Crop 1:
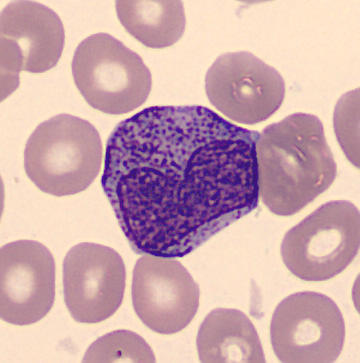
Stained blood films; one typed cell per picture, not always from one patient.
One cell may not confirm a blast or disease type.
Myelocyte.
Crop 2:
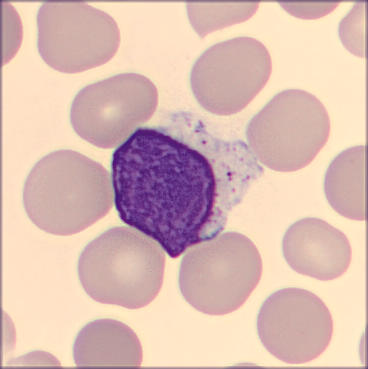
Large granular lymphocyte.
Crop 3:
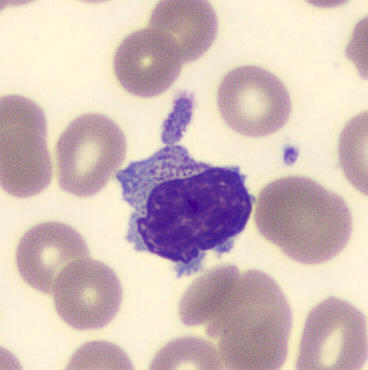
Large granular lymphocyte.
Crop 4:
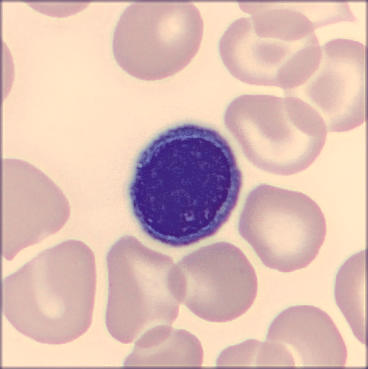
Erythroblast.
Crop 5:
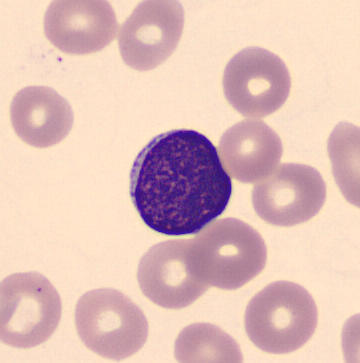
Lymphocyte.
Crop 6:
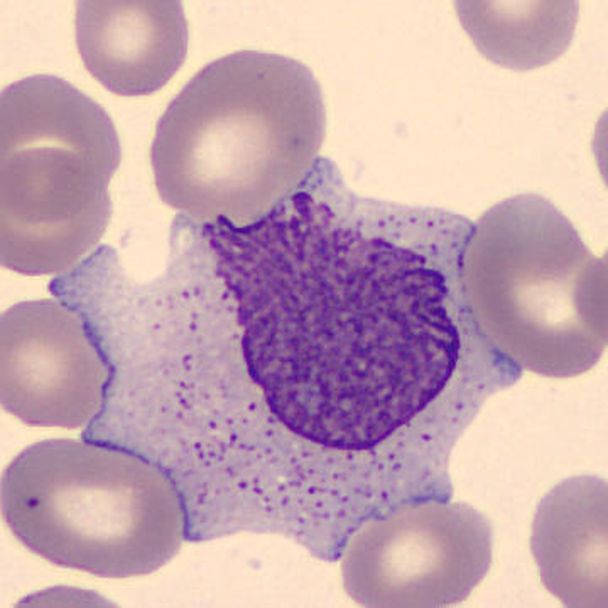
Large granular lymphocyte.
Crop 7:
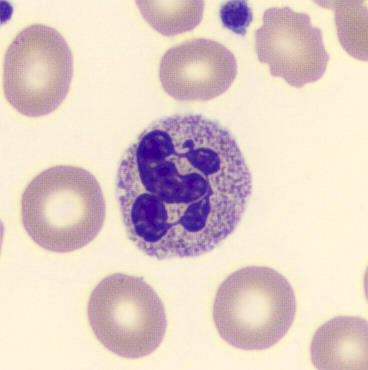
Neutrophil.
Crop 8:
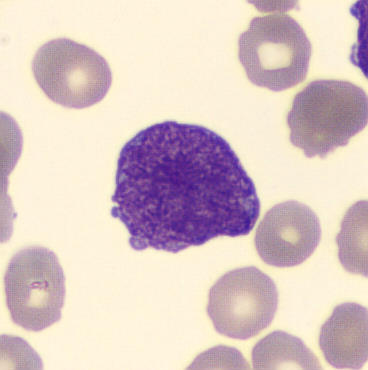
Acute promyelocytic leukemia (AML-M3) cell.